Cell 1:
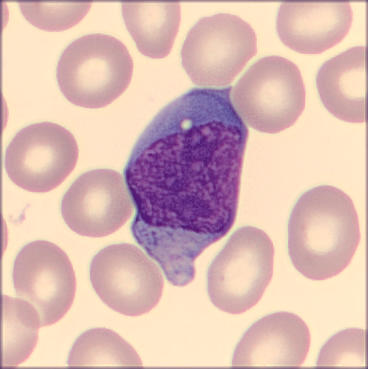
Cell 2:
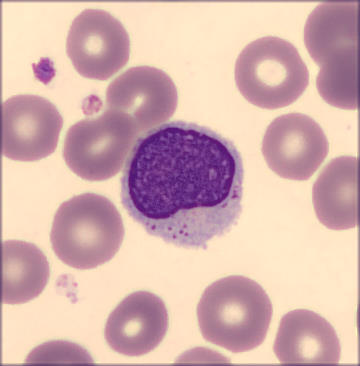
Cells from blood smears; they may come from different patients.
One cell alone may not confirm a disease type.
Cell 1: hyperbasophilic/activated lymphocyte
Cell 2: large granular lymphocyte